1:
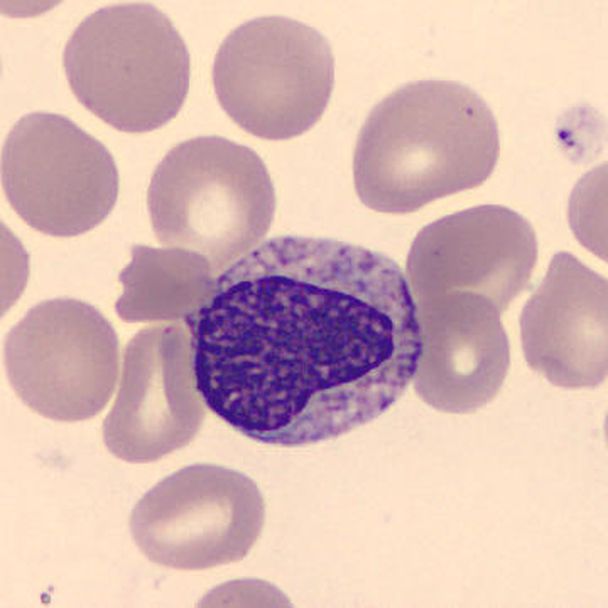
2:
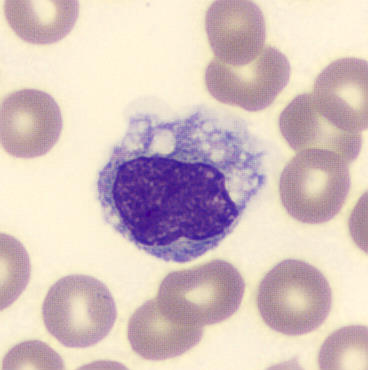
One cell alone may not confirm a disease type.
Cells from blood smears; they may come from different patients.
1: metamyelocyte
2: monocyte